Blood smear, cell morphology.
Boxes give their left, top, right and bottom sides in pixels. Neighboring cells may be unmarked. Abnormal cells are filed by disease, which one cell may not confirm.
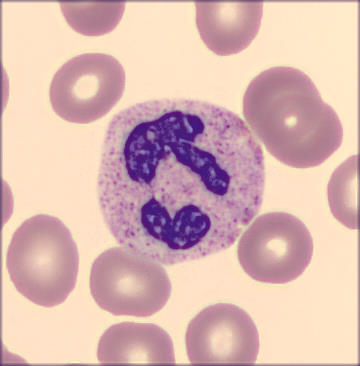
Neutrophil: left=94, top=94, right=265, bottom=265